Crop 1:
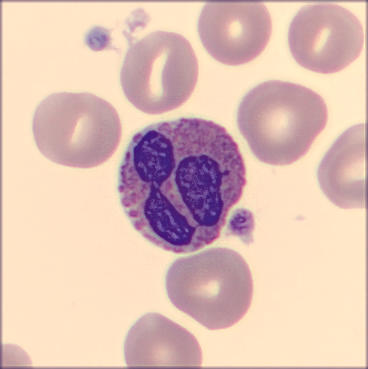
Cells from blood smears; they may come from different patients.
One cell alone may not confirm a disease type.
Eosinophil.
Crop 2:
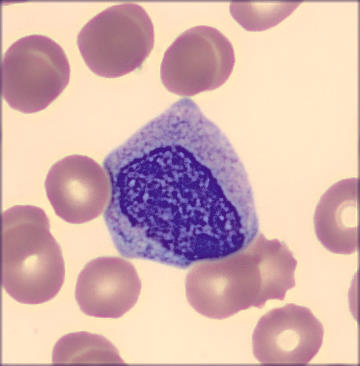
Myelocyte.
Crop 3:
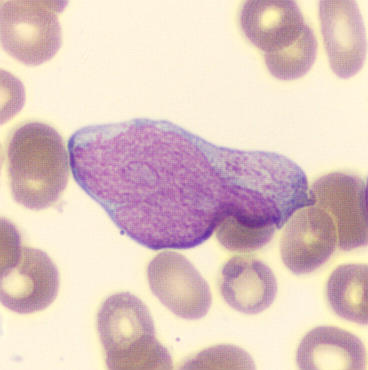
Acute promyelocytic leukemia (AML-M3) cell.
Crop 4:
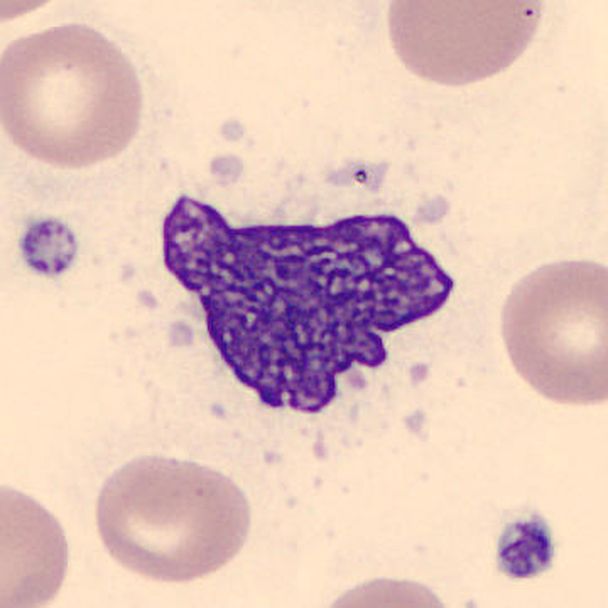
Lysed cell.
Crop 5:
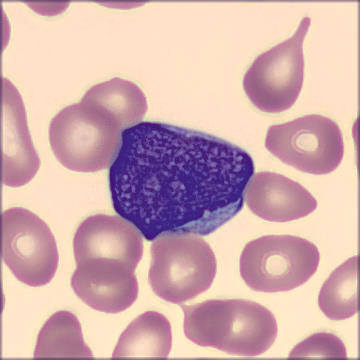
Undifferentiated blast.
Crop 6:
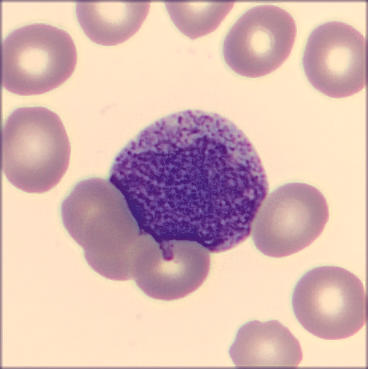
Myelocyte.